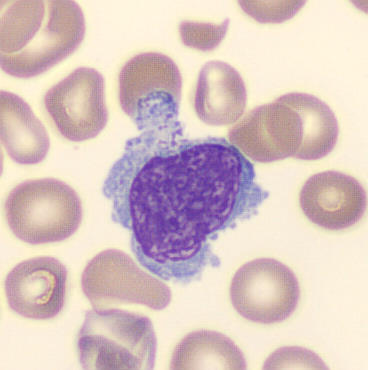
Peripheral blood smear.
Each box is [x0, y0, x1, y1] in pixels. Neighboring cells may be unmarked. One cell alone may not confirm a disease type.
Hyperbasophilic/activated lymphocyte: [98, 118, 266, 289]